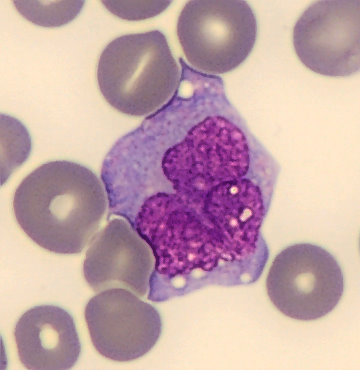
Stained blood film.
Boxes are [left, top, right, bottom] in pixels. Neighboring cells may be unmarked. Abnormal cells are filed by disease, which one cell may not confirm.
Monocyte: [98, 62, 278, 302]